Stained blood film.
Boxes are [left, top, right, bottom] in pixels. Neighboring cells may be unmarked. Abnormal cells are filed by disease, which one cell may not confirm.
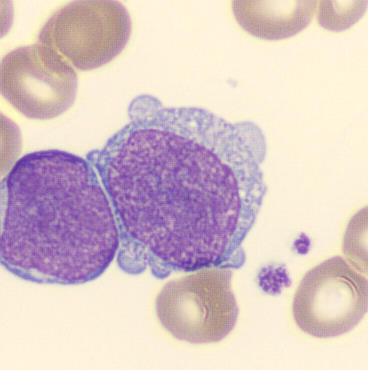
Monoblast: [6, 145, 100, 290]
Monoblast: [85, 96, 271, 280]